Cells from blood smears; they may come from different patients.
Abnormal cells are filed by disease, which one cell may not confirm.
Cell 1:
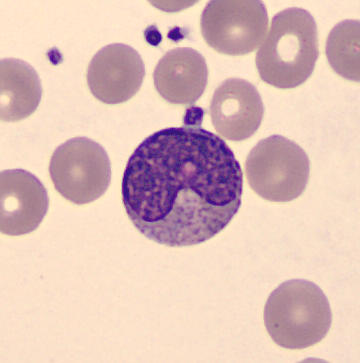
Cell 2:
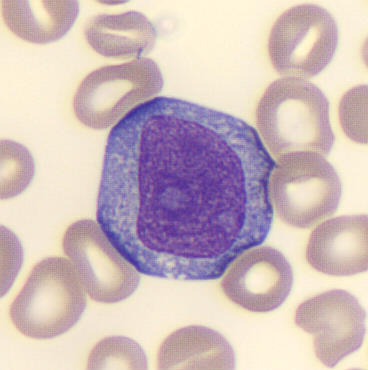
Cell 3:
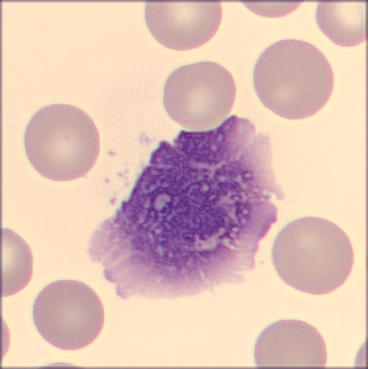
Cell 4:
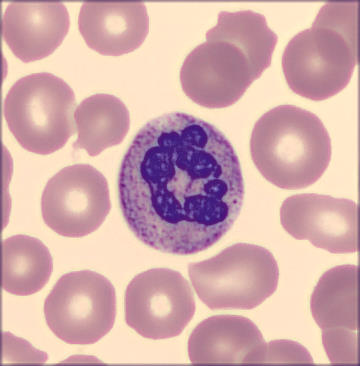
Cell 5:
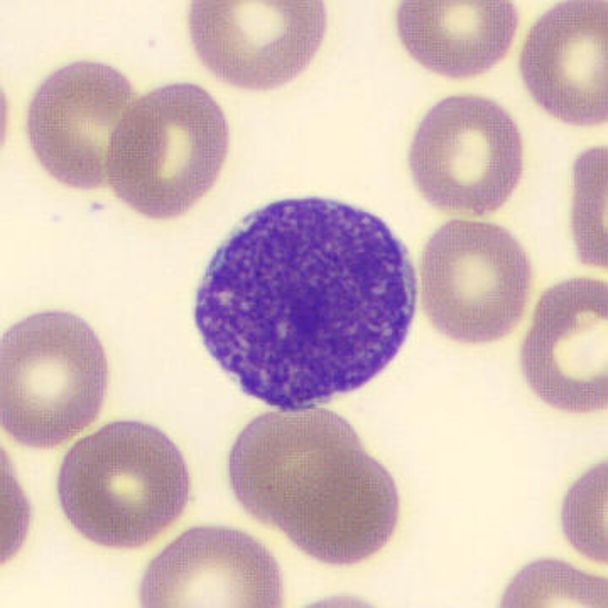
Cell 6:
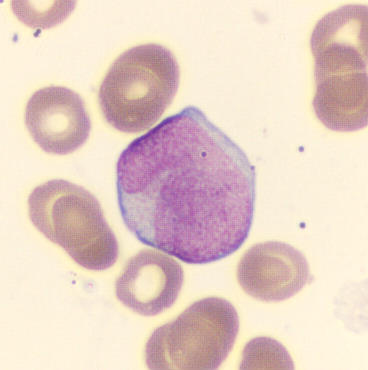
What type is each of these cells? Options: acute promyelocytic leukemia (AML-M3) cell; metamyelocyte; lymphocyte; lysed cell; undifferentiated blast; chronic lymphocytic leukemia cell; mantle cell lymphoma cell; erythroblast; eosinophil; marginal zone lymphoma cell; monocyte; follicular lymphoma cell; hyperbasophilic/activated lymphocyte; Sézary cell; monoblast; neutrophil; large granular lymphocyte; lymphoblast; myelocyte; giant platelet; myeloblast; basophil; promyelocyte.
Cell 1: metamyelocyte
Cell 2: monoblast
Cell 3: lysed cell
Cell 4: neutrophil
Cell 5: undifferentiated blast
Cell 6: acute promyelocytic leukemia (AML-M3) cell